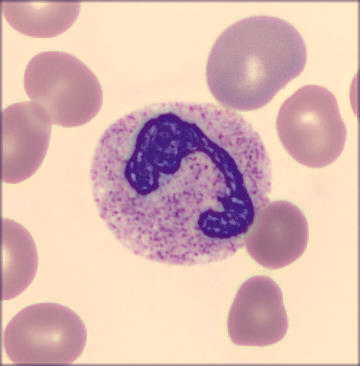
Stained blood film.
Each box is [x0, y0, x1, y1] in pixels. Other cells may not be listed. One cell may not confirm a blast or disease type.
Neutrophil: [89, 99, 266, 269]